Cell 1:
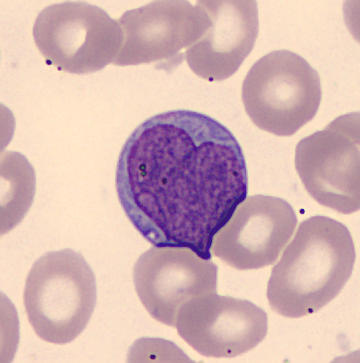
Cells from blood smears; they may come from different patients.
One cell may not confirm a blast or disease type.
Mantle cell lymphoma cell.
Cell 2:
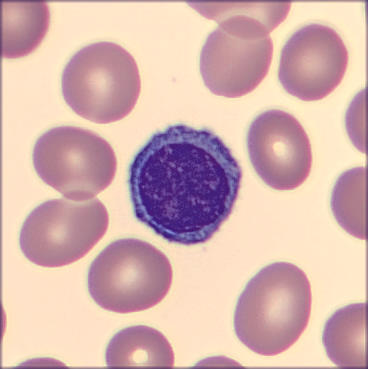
Lymphocyte.
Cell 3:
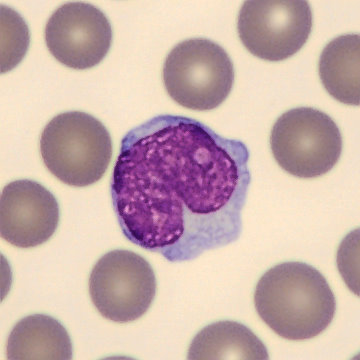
Follicular lymphoma cell.
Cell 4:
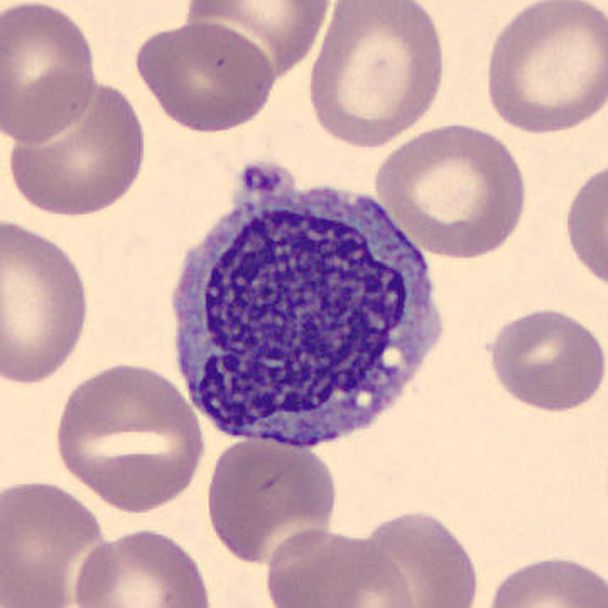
Monocyte.
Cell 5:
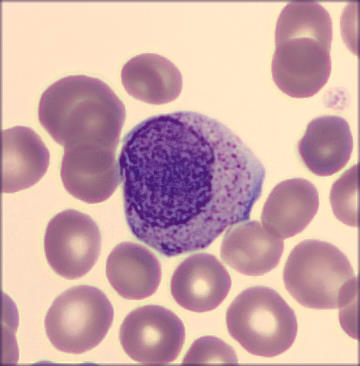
Myelocyte.
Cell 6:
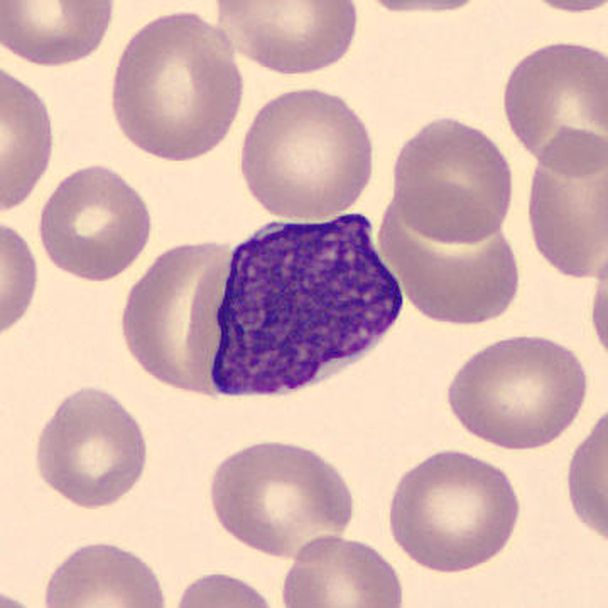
Follicular lymphoma cell.
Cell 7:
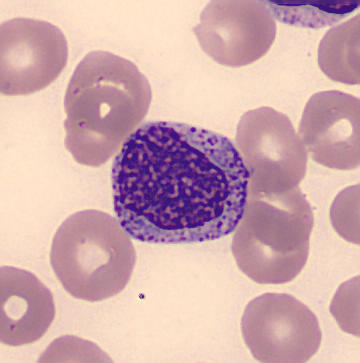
Myelocyte.
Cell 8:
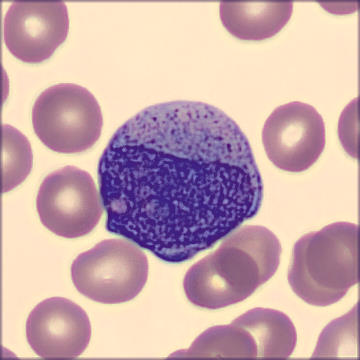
Acute promyelocytic leukemia (AML-M3) cell.